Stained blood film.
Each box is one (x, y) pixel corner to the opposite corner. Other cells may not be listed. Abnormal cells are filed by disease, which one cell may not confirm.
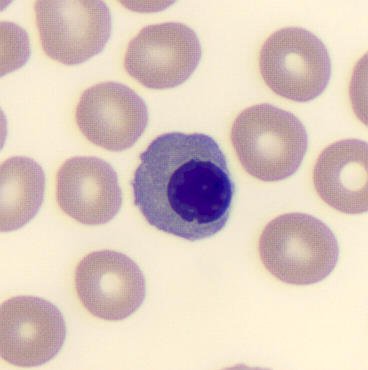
Erythroblast: (131, 128) to (236, 241)